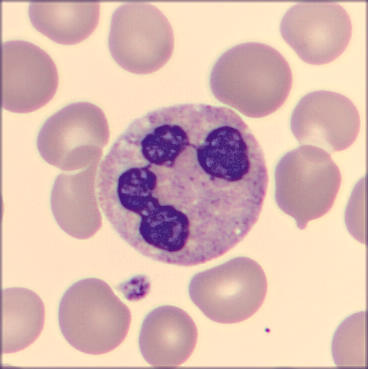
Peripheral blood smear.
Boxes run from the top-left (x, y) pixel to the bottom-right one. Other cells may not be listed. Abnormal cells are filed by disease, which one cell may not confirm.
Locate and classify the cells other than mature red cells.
Neutrophil: (96, 99) to (267, 269)